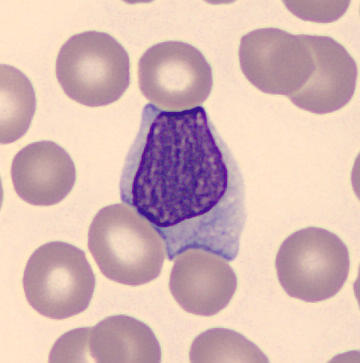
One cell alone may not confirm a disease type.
Blood smear, cell morphology.
Classified as a hyperbasophilic/activated lymphocyte.